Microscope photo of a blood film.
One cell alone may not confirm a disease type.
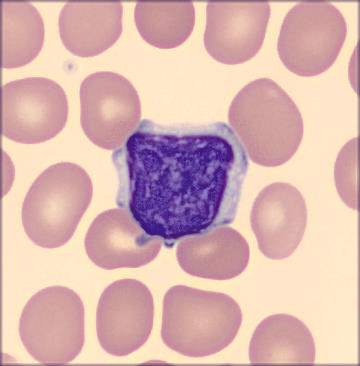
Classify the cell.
Chronic lymphocytic leukemia cell.